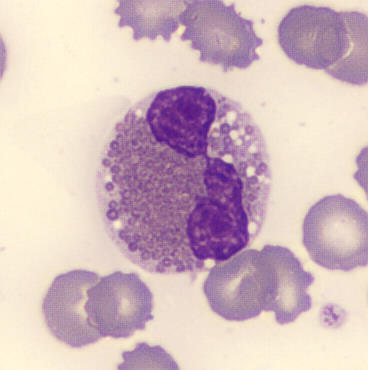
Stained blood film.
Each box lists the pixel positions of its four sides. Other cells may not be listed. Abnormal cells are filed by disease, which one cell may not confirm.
Eosinophil: left=92, top=82, right=272, bottom=277